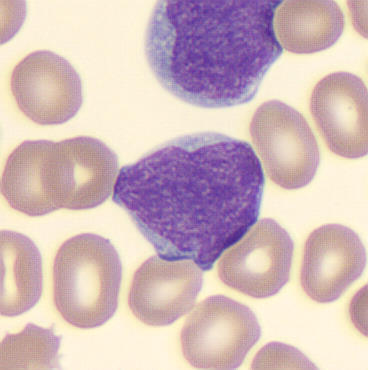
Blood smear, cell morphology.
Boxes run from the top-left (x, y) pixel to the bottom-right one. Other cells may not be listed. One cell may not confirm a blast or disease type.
Mantle cell lymphoma cell: (114, 124) to (267, 268)
Mantle cell lymphoma cell: (127, 0) to (270, 104)